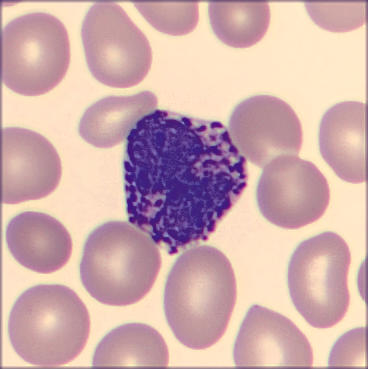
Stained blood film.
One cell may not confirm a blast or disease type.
The cell is a basophil.